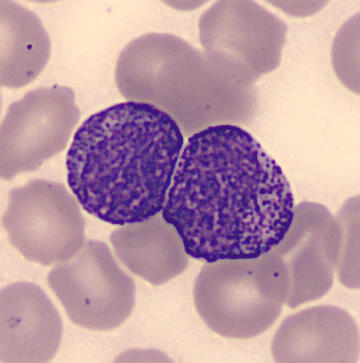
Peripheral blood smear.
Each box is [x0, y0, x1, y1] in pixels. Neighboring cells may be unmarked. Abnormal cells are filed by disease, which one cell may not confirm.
Myelocyte: [163, 122, 292, 261]